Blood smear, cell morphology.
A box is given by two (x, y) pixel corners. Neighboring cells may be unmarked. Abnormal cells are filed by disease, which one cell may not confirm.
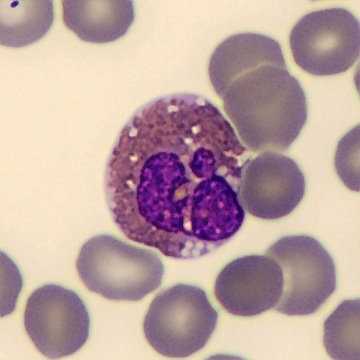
(102, 90)-(249, 263): eosinophil